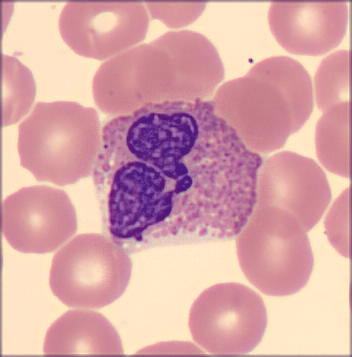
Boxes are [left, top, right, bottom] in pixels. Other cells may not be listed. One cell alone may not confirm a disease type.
Stained blood film.
[90, 96, 261, 252]: eosinophil